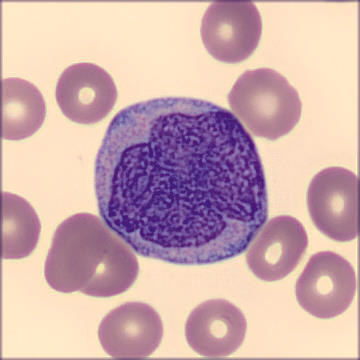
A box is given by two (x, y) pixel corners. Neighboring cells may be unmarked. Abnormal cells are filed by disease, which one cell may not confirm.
Peripheral blood smear.
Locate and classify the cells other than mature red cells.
Acute promyelocytic leukemia (AML-M3) cell: (91, 94)-(271, 267)